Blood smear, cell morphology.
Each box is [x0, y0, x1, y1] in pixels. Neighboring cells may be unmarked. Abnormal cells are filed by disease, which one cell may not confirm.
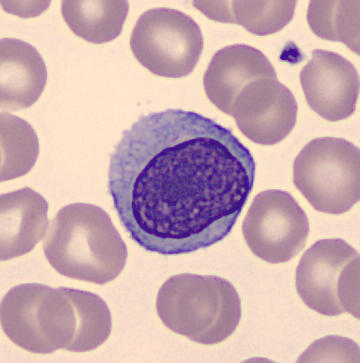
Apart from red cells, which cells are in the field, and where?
Hyperbasophilic/activated lymphocyte: [106, 108, 256, 256]